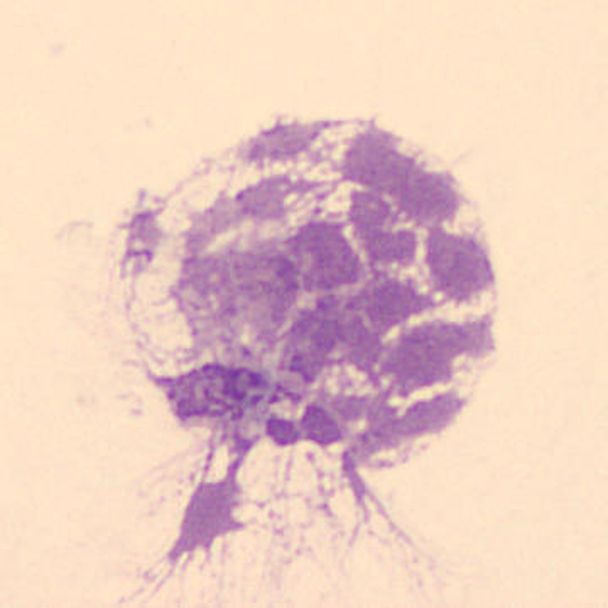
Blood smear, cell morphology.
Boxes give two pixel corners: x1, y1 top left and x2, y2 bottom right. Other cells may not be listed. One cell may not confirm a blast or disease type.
x1=121 y1=107 x2=496 y2=545: lysed cell